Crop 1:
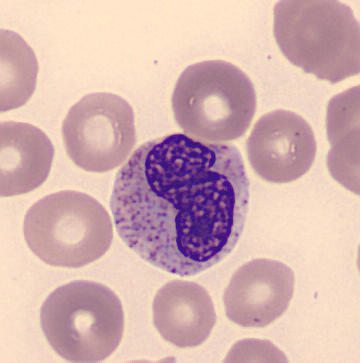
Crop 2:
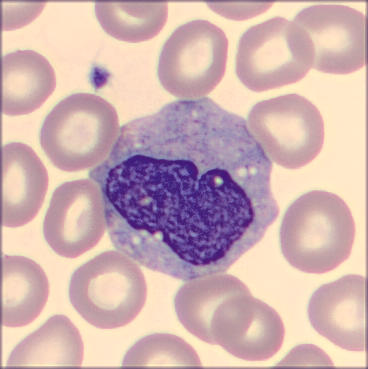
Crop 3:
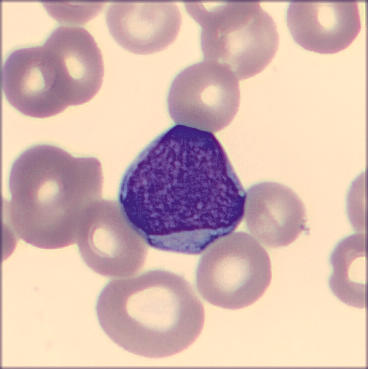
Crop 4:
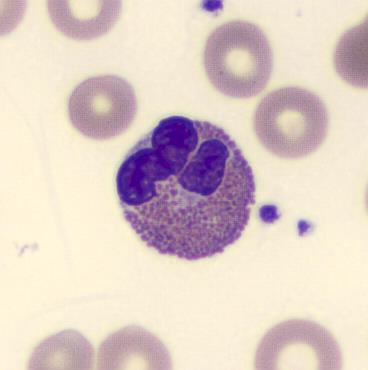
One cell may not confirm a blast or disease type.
Stained blood films; one typed cell per picture, not always from one patient.
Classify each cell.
Crop 1: metamyelocyte
Crop 2: monocyte
Crop 3: undifferentiated blast
Crop 4: eosinophil